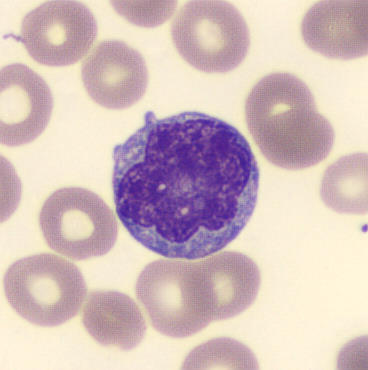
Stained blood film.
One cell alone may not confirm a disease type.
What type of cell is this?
Monocyte.